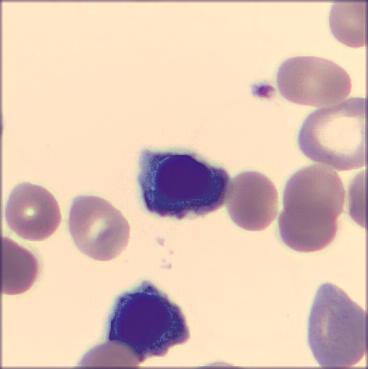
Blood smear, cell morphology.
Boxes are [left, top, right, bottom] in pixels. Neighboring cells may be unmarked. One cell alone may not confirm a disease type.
[101, 279, 190, 361]: erythroblast
[134, 145, 230, 220]: erythroblast